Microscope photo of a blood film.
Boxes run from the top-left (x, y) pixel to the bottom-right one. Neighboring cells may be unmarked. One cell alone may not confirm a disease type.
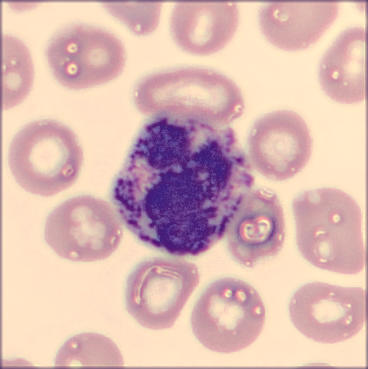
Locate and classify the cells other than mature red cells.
Basophil: (107, 104) to (251, 258)